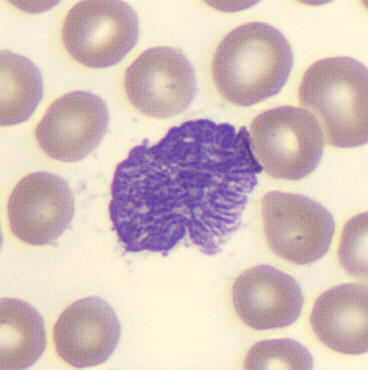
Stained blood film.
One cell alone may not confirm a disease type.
The cell is a lysed cell.